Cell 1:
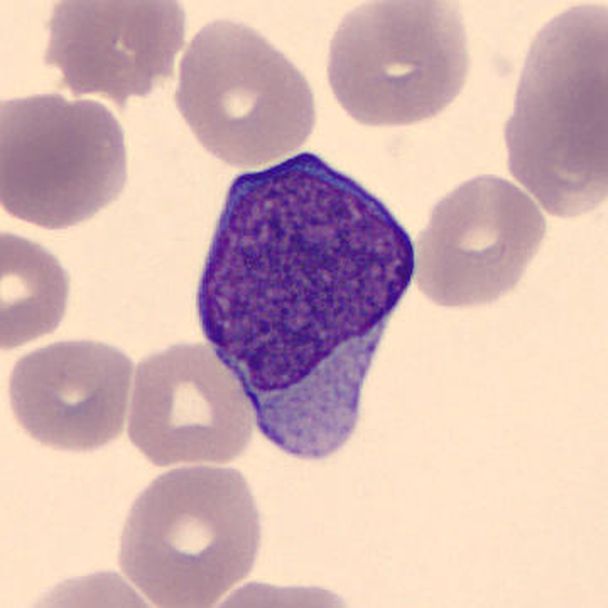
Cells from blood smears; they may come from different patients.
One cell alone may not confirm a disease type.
Myeloblast.
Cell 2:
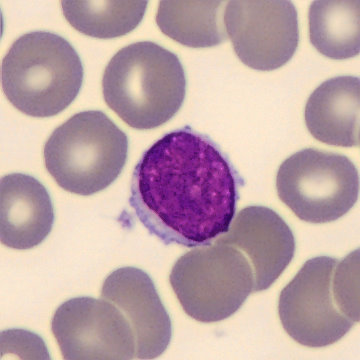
Lymphocyte.